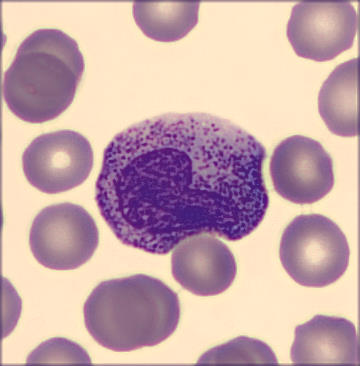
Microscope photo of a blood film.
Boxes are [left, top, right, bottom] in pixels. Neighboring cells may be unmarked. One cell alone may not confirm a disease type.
Myelocyte: [93, 108, 271, 256]